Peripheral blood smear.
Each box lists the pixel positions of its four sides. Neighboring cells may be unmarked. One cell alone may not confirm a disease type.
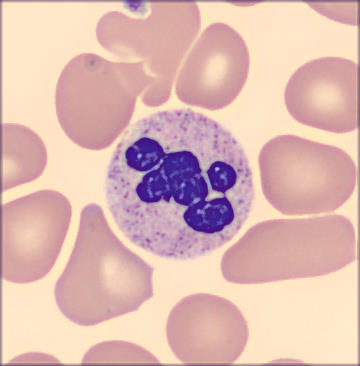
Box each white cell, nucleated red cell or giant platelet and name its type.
Neutrophil: left=101, top=108, right=254, bottom=263